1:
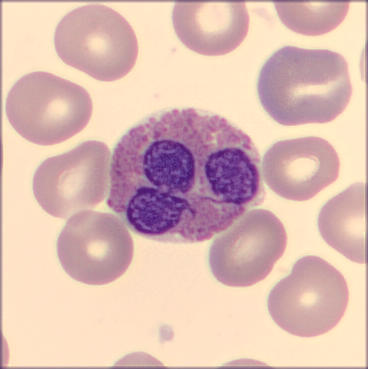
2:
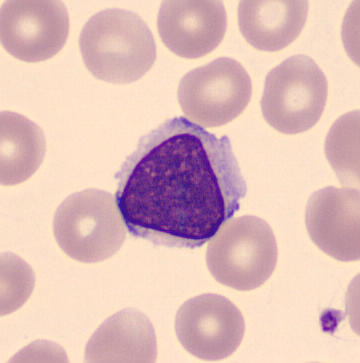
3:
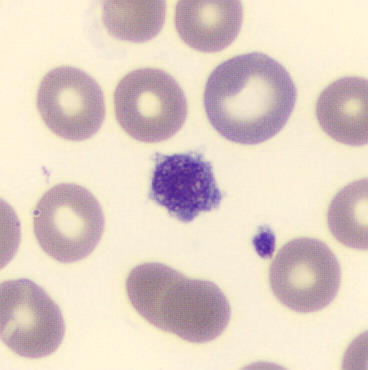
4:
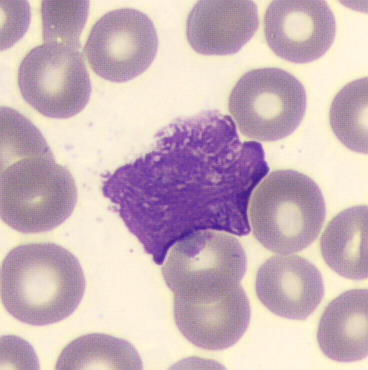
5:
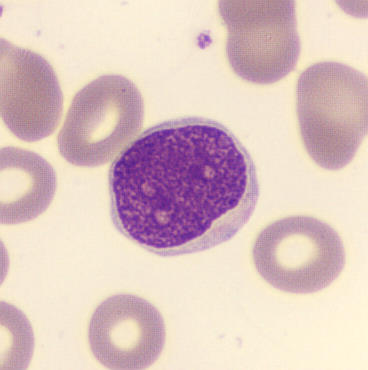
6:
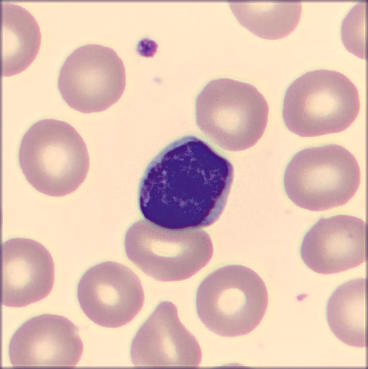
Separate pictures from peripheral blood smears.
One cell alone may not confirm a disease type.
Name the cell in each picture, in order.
1: eosinophil
2: marginal zone lymphoma cell
3: giant platelet
4: lysed cell
5: myeloblast
6: chronic lymphocytic leukemia cell